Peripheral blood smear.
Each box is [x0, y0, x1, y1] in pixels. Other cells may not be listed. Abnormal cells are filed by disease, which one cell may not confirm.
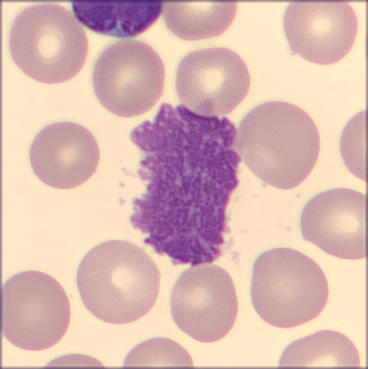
[122, 100, 241, 268]: lysed cell